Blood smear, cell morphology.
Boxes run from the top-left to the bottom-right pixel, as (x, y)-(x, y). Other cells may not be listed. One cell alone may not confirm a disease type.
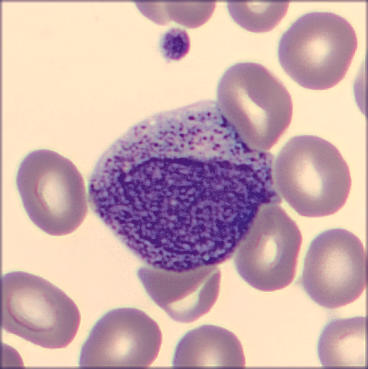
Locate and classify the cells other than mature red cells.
Promyelocyte: (86, 101)-(276, 281)